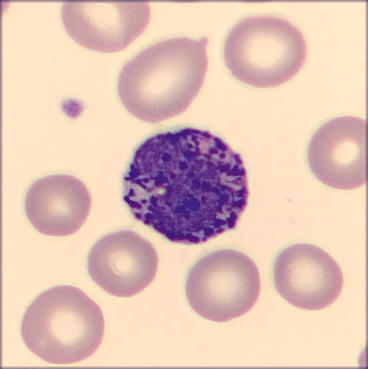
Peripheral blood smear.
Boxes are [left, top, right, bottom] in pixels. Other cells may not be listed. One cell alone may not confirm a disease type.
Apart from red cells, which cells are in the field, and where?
Basophil: [119, 124, 250, 247]